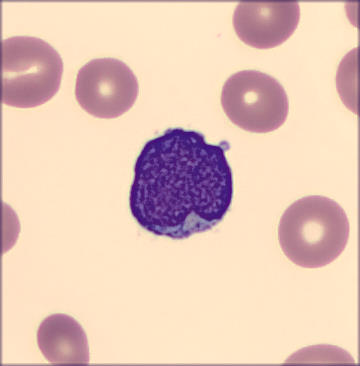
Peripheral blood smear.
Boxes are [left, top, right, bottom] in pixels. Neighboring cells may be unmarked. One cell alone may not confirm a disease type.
Lymphoblast: [127, 125, 234, 240]